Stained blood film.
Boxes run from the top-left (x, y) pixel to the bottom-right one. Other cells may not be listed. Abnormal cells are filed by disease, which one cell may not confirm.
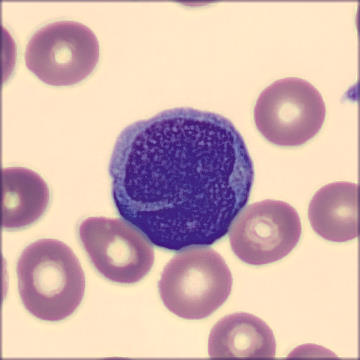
Acute promyelocytic leukemia (AML-M3) cell: (107, 103) to (256, 250)